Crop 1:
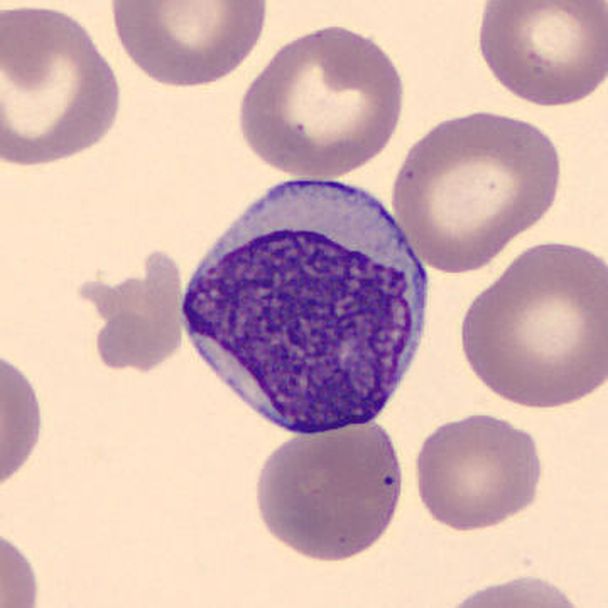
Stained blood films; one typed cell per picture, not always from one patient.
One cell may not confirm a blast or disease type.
Myeloblast.
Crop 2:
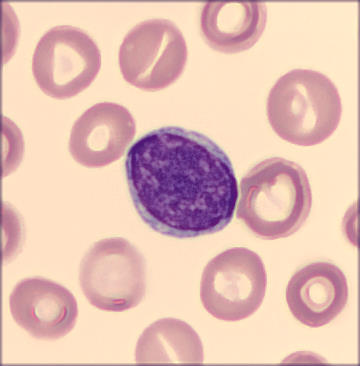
Chronic lymphocytic leukemia cell.
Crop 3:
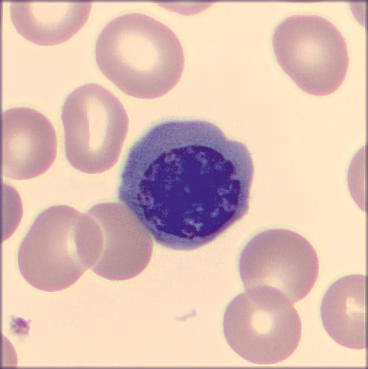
Erythroblast.
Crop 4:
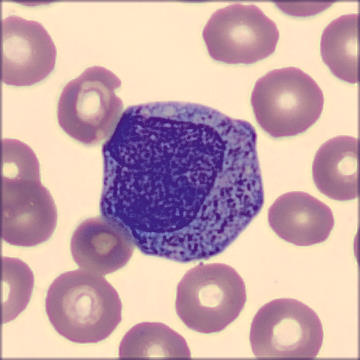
Acute promyelocytic leukemia (AML-M3) cell.
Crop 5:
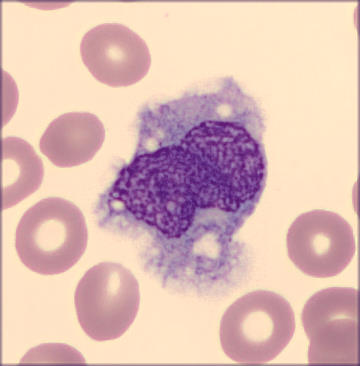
Monocyte.
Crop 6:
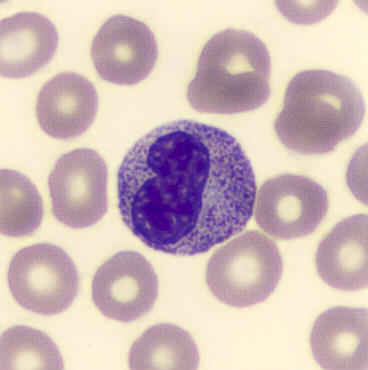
Metamyelocyte.